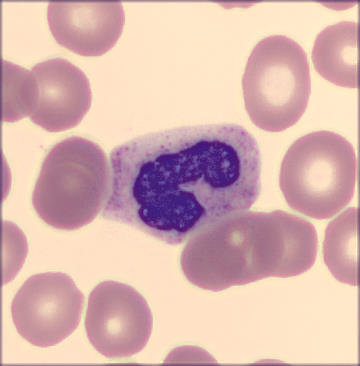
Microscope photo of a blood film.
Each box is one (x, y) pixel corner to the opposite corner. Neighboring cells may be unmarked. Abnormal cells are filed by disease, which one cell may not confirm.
(102, 121) to (262, 246): neutrophil